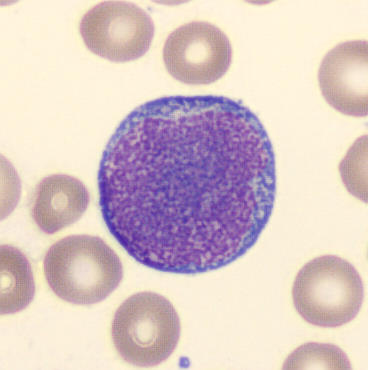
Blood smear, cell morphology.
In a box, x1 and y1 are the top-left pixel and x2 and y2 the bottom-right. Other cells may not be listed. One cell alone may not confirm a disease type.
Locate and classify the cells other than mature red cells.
Monoblast: x1=94 y1=88 x2=279 y2=279